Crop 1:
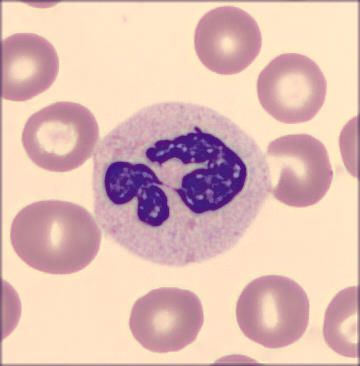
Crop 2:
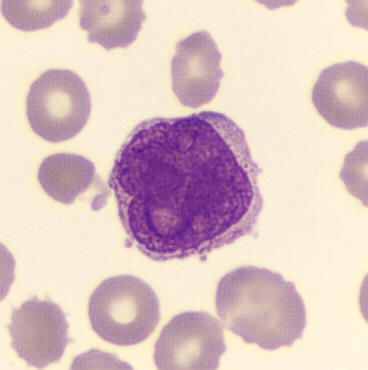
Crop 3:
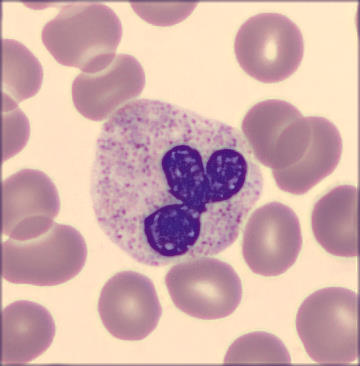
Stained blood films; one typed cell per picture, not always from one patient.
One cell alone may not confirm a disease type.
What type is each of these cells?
Crop 1: neutrophil
Crop 2: acute promyelocytic leukemia (AML-M3) cell
Crop 3: neutrophil